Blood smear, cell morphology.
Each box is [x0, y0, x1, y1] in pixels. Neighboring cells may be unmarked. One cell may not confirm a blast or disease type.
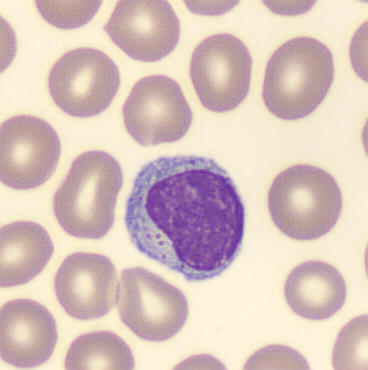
[123, 150, 249, 282]: large granular lymphocyte